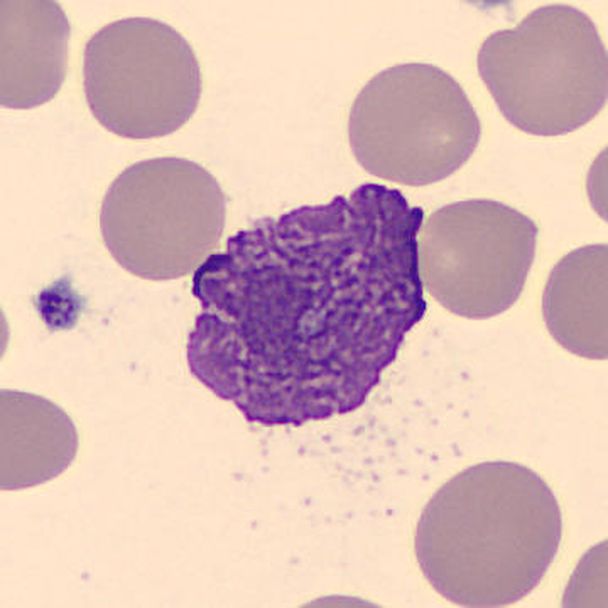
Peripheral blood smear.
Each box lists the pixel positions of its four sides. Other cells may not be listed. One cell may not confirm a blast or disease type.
Lysed cell: left=186, top=183, right=429, bottom=432